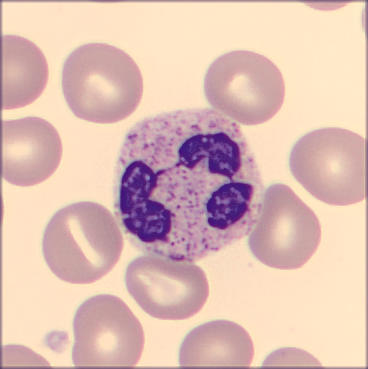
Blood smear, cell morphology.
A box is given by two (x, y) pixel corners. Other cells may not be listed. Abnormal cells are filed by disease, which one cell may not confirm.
Neutrophil: (112, 107)-(264, 263)